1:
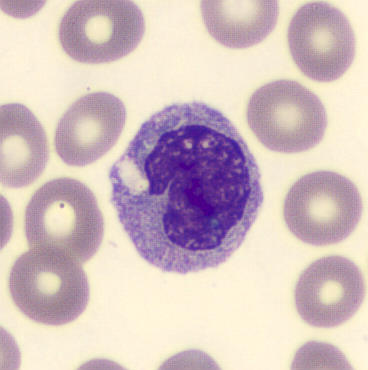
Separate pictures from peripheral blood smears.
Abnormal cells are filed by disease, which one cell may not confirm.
Monocyte.
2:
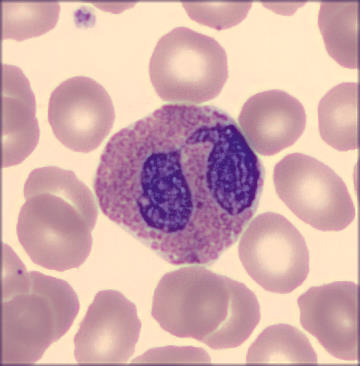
Eosinophil.
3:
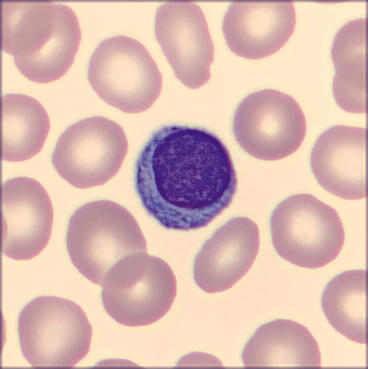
Lymphocyte.
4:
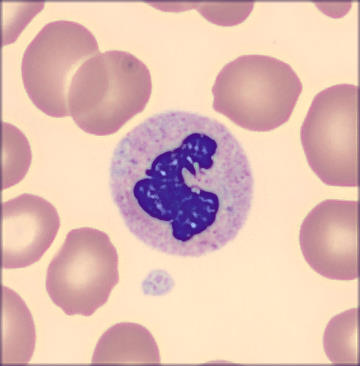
Neutrophil.